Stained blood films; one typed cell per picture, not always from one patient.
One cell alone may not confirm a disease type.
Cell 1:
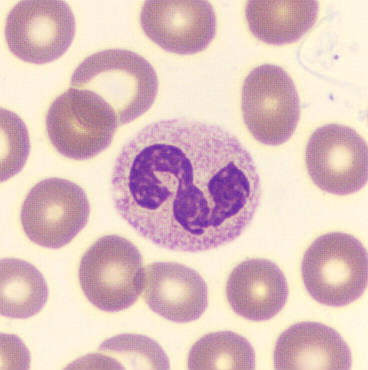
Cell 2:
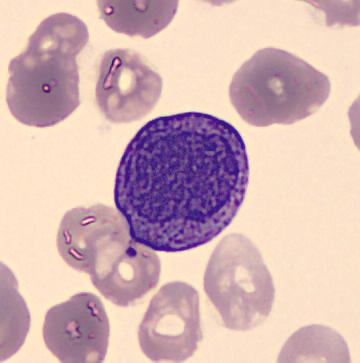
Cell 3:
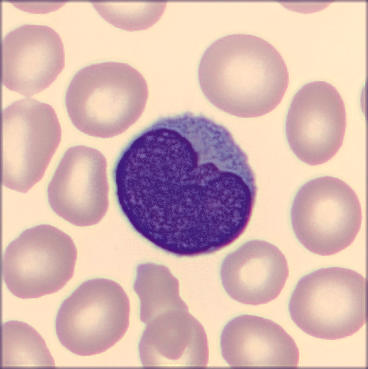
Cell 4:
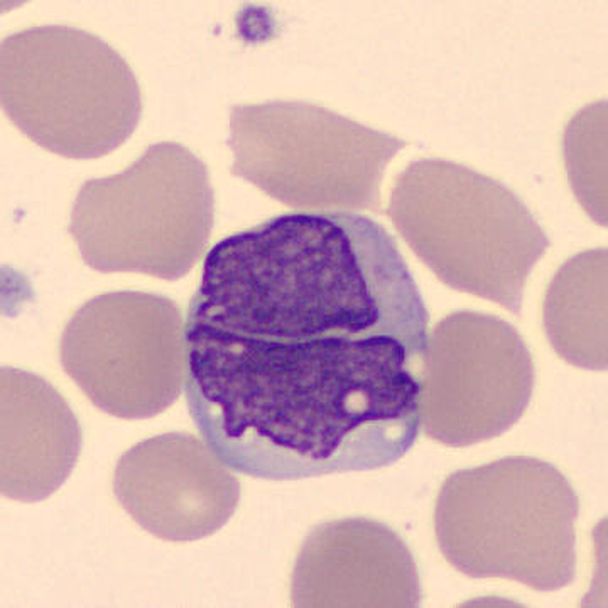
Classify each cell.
Cell 1: neutrophil
Cell 2: acute promyelocytic leukemia (AML-M3) cell
Cell 3: Sézary cell
Cell 4: monocyte